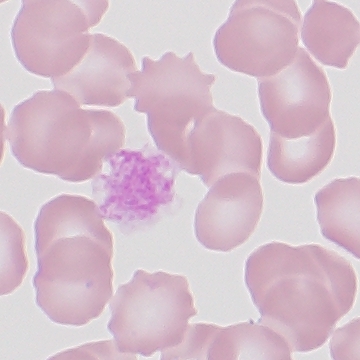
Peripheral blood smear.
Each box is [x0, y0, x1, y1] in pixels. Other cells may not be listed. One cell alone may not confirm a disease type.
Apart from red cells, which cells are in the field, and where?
Giant platelet: [92, 147, 180, 234]